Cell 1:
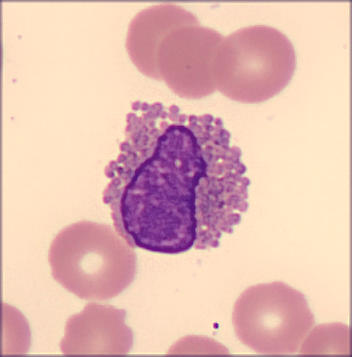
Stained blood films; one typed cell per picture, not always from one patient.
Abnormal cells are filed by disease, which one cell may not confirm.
Eosinophil.
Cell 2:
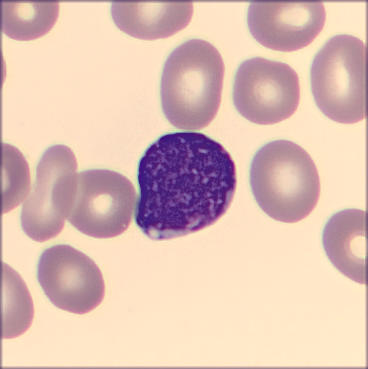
Lymphoblast.
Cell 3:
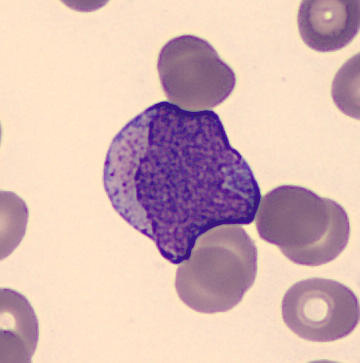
Acute promyelocytic leukemia (AML-M3) cell.
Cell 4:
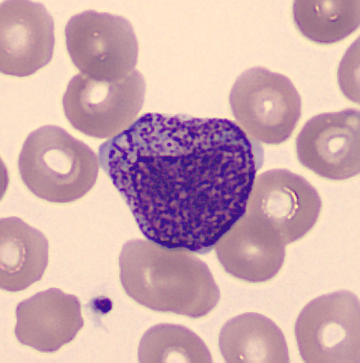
Myelocyte.